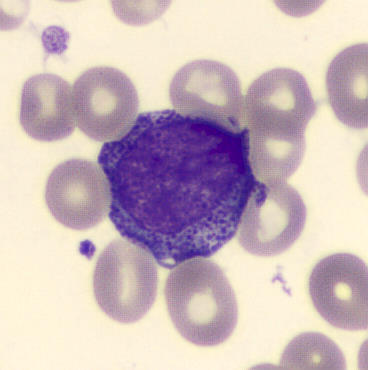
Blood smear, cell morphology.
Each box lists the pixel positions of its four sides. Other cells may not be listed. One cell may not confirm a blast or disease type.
Promyelocyte: left=95, top=105, right=258, bottom=269